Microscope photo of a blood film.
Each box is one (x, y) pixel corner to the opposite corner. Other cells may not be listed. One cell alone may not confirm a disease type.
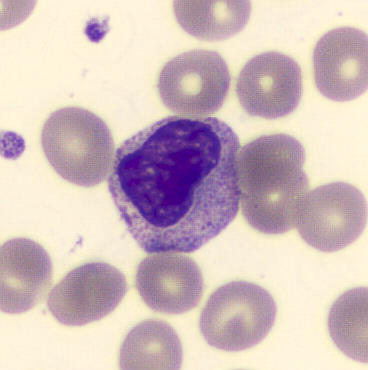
Metamyelocyte: (107, 113) to (243, 257)